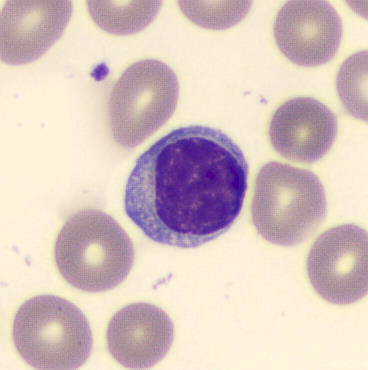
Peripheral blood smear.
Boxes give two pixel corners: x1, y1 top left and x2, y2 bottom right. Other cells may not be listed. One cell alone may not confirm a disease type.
Lymphocyte: x1=122 y1=123 x2=251 y2=251